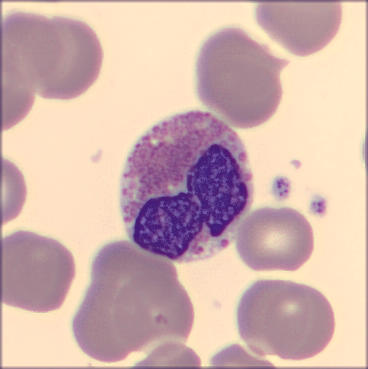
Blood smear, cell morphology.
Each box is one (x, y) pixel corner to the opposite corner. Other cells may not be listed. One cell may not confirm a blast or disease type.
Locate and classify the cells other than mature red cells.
Eosinophil: (116, 109) to (255, 265)